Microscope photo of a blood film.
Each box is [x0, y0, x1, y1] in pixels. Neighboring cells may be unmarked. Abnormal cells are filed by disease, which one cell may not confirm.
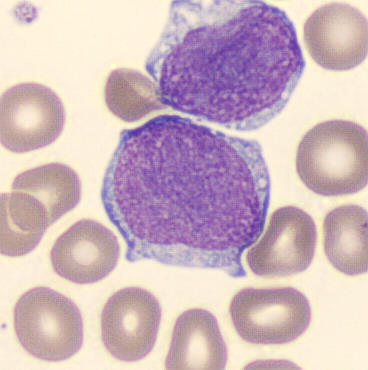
[97, 110, 274, 274]: monoblast
[144, 5, 287, 111]: monoblast